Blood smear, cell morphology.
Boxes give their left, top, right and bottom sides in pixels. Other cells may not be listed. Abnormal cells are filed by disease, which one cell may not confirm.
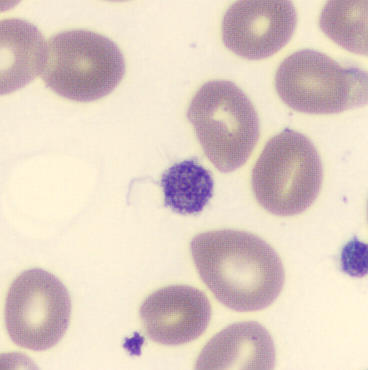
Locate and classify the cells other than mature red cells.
Giant platelet: left=141, top=149, right=223, bottom=221